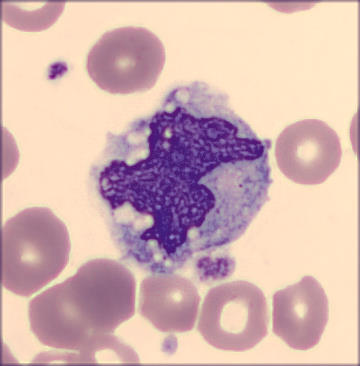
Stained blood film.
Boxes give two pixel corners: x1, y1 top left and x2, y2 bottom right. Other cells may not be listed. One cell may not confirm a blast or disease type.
x1=89 y1=82 x2=270 y2=275: monocyte